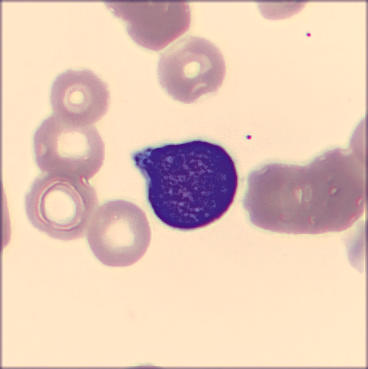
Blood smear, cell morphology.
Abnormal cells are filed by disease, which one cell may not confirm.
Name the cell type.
The cell is a lymphoblast.